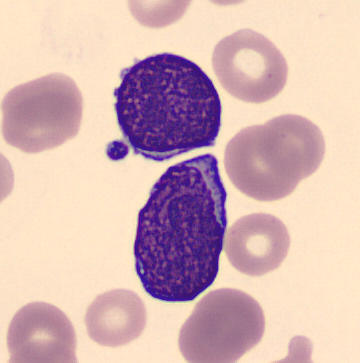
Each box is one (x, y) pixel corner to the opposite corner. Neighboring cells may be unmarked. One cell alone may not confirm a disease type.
Microscope photo of a blood film.
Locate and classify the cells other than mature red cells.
Lymphoblast: (112, 50) to (221, 162)
Lymphoblast: (131, 153) to (227, 301)